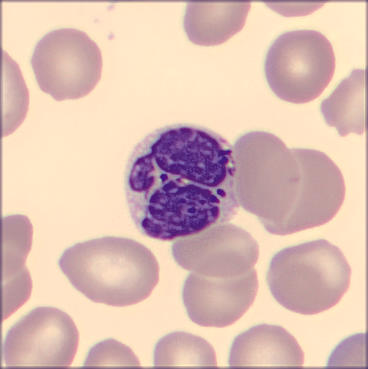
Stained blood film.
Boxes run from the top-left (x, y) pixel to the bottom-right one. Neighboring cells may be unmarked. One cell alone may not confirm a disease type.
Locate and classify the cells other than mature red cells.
Basophil: (124, 121) to (238, 242)